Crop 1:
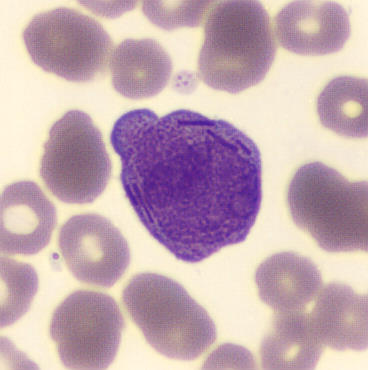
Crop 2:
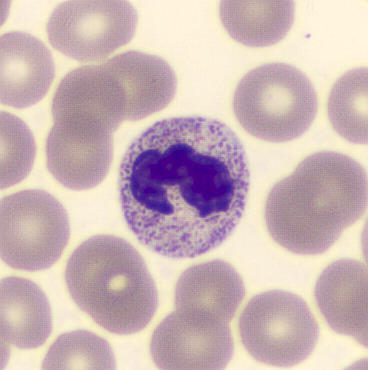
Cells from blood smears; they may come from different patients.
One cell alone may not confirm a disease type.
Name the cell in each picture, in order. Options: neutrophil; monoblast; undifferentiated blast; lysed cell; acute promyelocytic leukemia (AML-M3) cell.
Crop 1: acute promyelocytic leukemia (AML-M3) cell
Crop 2: neutrophil